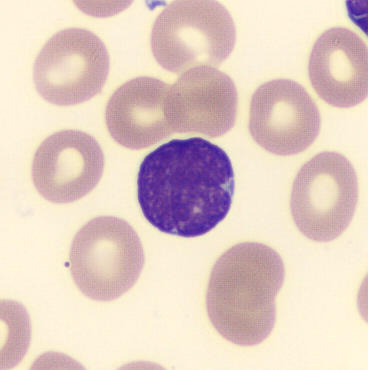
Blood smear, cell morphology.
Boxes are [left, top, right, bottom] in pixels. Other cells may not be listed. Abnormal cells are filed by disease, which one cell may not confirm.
Mantle cell lymphoma cell: [135, 135, 237, 240]